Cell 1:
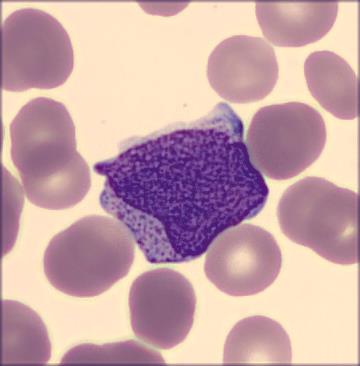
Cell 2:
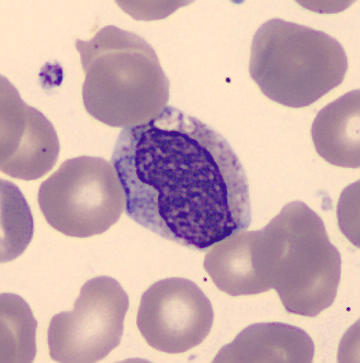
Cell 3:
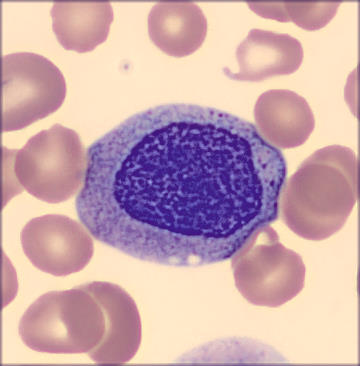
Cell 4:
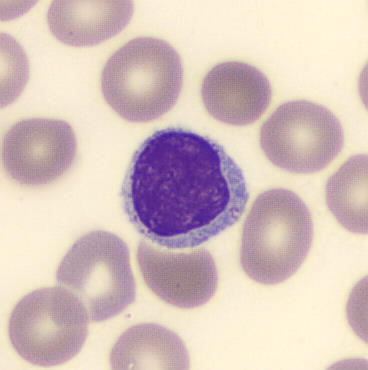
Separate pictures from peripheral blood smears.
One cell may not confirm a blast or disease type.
Cell 1: acute promyelocytic leukemia (AML-M3) cell
Cell 2: metamyelocyte
Cell 3: myelocyte
Cell 4: lymphocyte